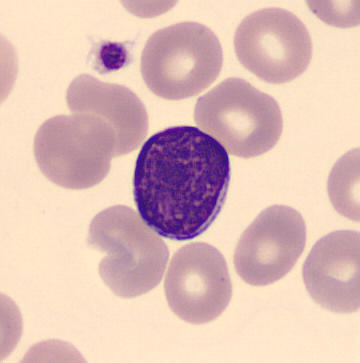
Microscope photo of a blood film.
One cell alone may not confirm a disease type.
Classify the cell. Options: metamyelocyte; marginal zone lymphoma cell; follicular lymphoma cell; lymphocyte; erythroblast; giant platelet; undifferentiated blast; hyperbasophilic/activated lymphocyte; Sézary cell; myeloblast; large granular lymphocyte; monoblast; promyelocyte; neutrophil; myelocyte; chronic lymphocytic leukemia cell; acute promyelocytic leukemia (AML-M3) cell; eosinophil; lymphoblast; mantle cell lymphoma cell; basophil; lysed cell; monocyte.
Chronic lymphocytic leukemia cell.